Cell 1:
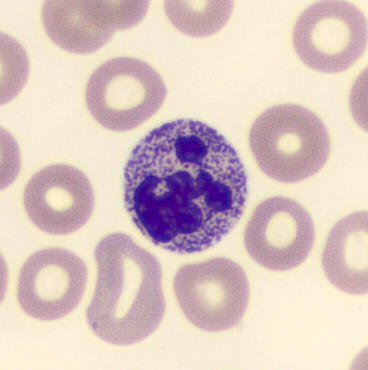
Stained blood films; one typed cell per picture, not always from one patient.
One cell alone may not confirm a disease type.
Neutrophil.
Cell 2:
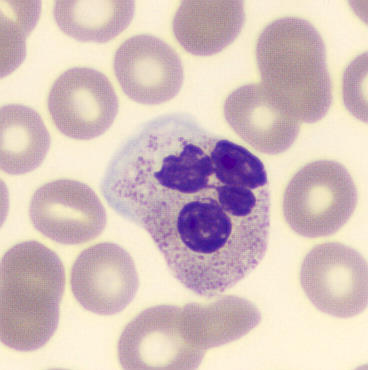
Neutrophil.
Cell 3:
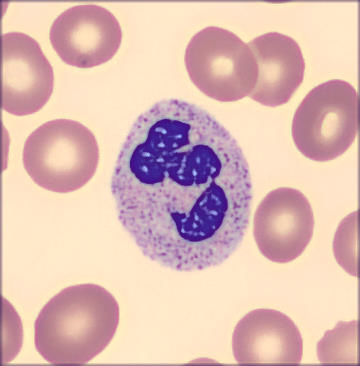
Neutrophil.